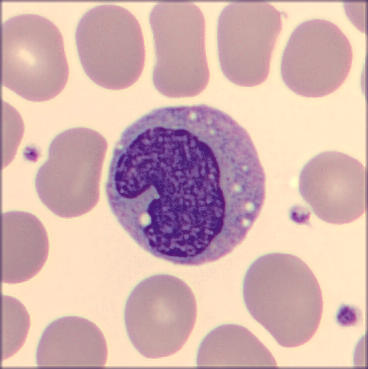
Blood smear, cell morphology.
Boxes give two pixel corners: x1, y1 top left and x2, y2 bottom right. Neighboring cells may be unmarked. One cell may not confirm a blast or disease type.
Monocyte: x1=103 y1=104 x2=265 y2=267